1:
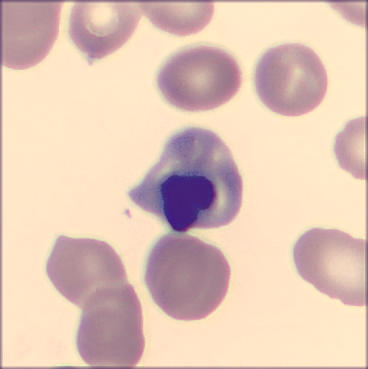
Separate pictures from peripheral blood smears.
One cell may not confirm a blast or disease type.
Erythroblast.
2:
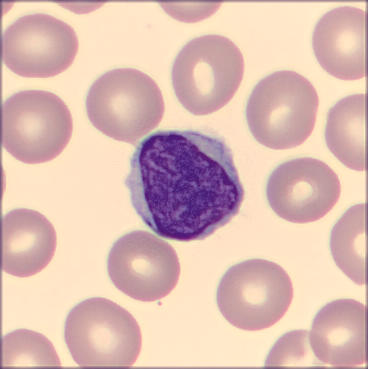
Chronic lymphocytic leukemia cell.
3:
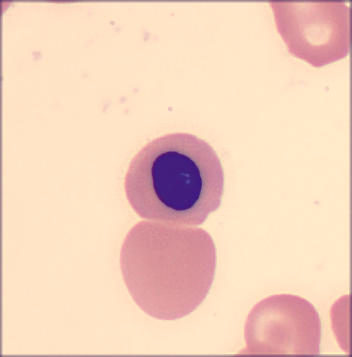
Erythroblast.
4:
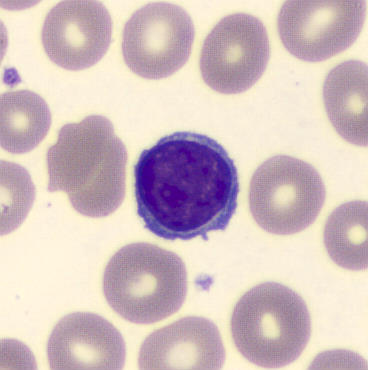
Lymphocyte.